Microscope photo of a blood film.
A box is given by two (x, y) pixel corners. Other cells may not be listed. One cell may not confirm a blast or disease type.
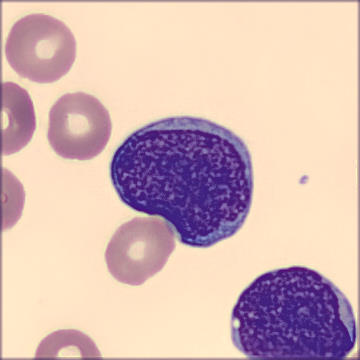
Undifferentiated blast: (109, 112)-(256, 250)